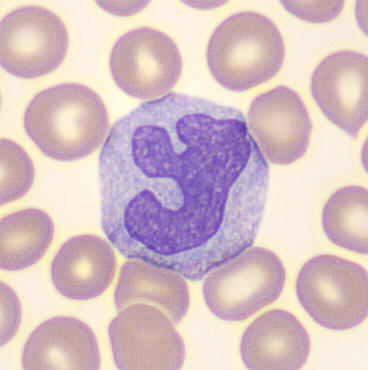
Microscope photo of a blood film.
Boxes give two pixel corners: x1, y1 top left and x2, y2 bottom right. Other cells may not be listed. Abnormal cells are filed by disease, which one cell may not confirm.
x1=94 y1=83 x2=272 y2=286: monocyte